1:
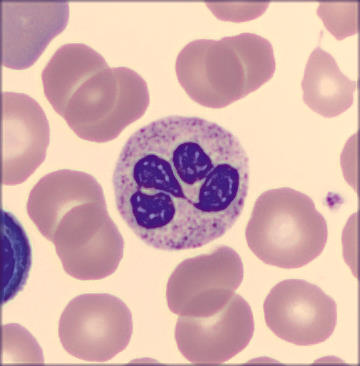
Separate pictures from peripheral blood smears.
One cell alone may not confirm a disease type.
Neutrophil.
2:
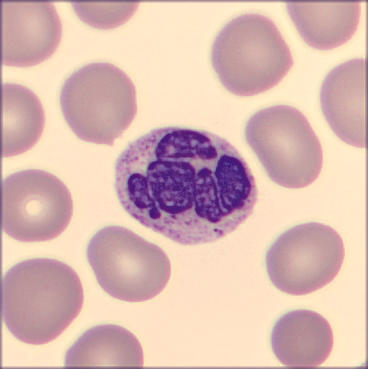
Neutrophil.
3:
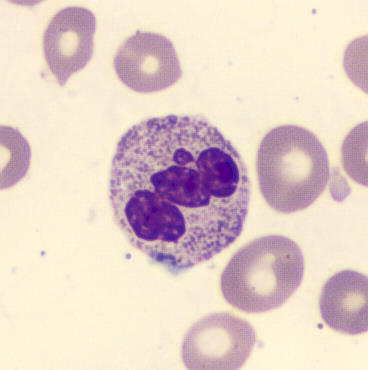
Neutrophil.
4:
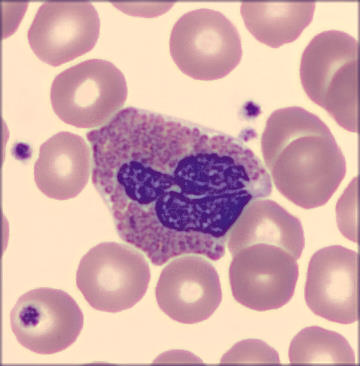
Eosinophil.
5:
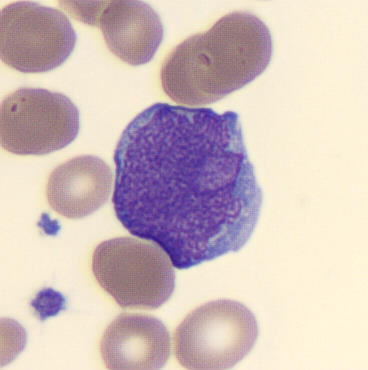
Undifferentiated blast.
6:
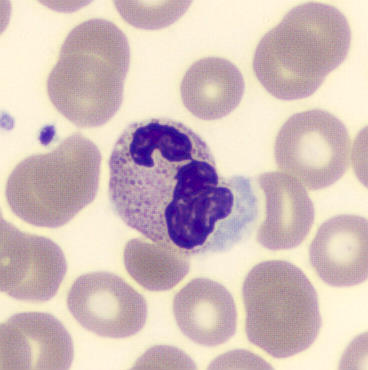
Neutrophil.